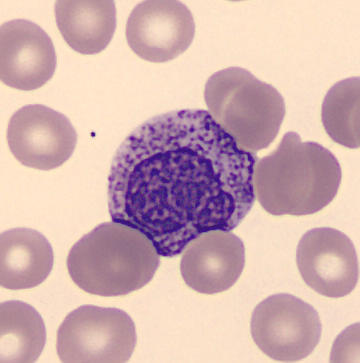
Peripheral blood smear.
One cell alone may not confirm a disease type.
Myelocyte.